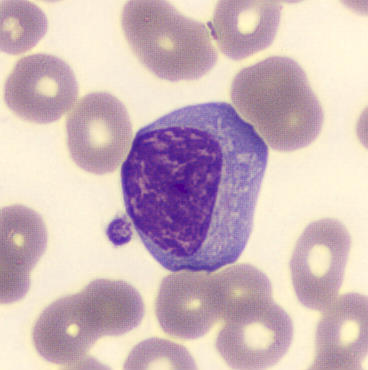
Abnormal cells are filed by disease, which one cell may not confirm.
Microscope photo of a blood film.
Hyperbasophilic/activated lymphocyte.